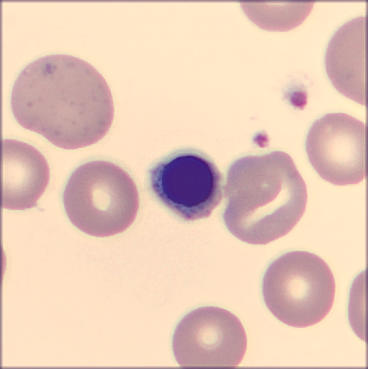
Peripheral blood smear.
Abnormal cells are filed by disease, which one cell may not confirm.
Erythroblast.